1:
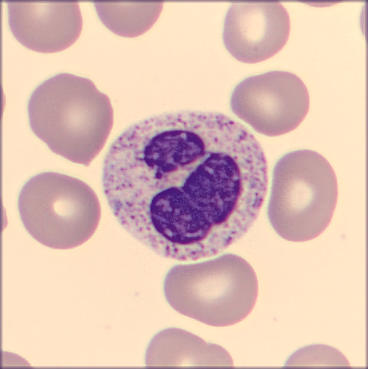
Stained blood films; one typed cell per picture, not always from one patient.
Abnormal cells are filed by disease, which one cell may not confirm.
Neutrophil.
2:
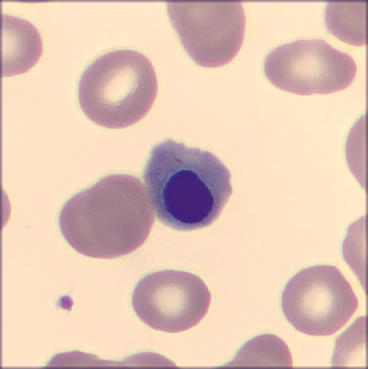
Erythroblast.
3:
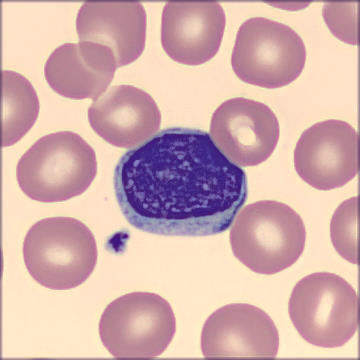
Chronic lymphocytic leukemia cell.
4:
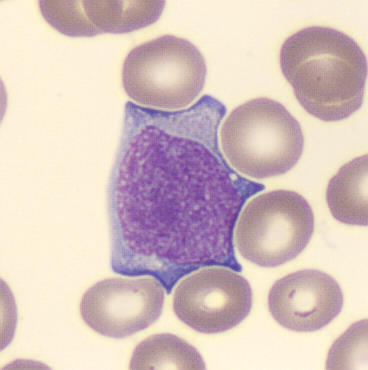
Undifferentiated blast.